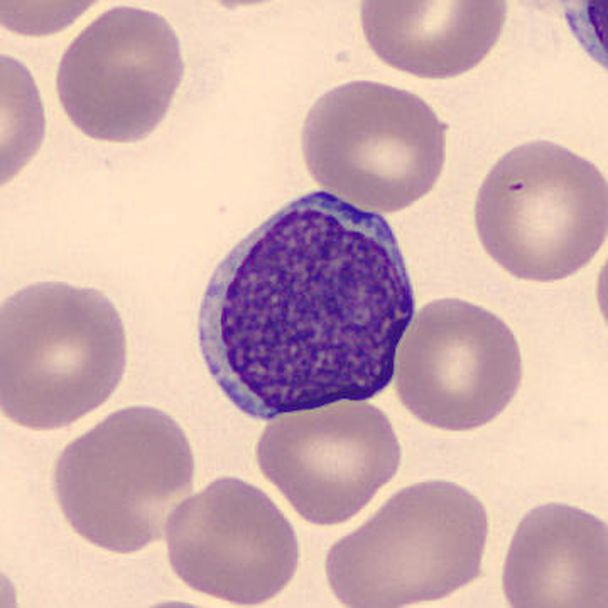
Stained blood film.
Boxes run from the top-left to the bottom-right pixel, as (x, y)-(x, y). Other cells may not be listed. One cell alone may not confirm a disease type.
(198, 189)-(420, 423): marginal zone lymphoma cell
(558, 0)-(607, 95): marginal zone lymphoma cell